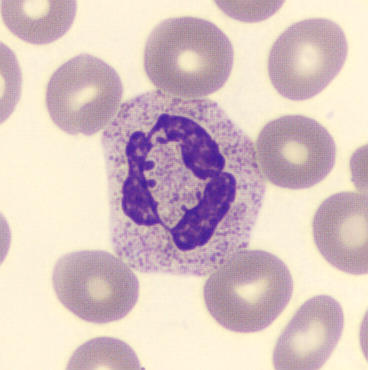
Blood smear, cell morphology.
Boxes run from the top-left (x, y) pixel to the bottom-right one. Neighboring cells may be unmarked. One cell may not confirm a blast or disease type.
(97, 84) to (266, 278): neutrophil